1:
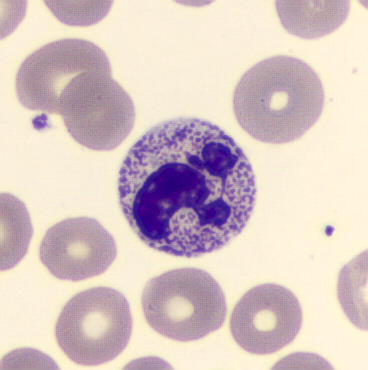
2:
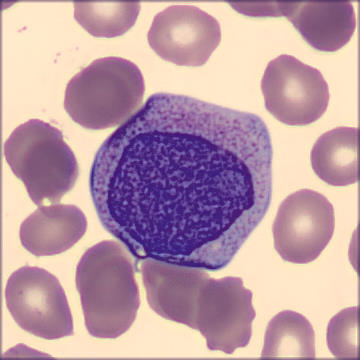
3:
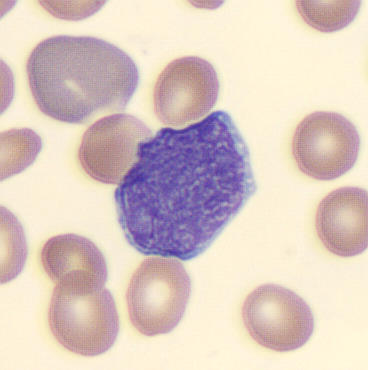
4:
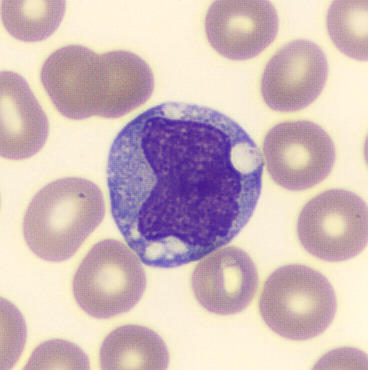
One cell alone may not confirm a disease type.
Stained blood films; one typed cell per picture, not always from one patient.
1: neutrophil
2: acute promyelocytic leukemia (AML-M3) cell
3: lymphoblast
4: monocyte